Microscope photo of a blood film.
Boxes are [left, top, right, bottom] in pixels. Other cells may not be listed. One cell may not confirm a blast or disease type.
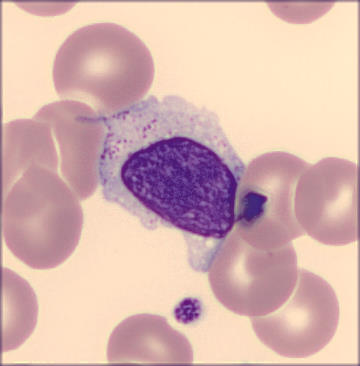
Large granular lymphocyte: [98, 94, 244, 275]